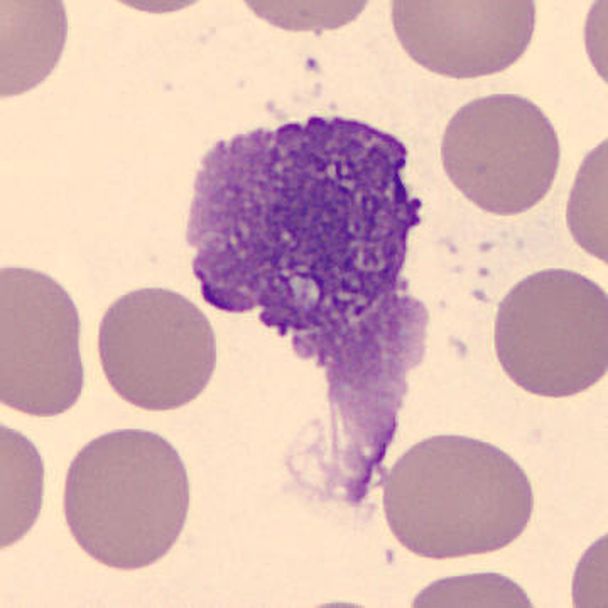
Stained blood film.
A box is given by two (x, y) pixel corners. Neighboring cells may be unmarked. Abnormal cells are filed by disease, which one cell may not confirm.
Lysed cell: (189, 107)-(429, 537)